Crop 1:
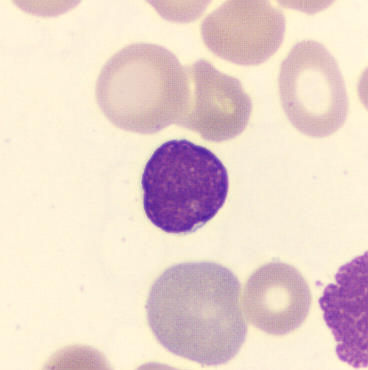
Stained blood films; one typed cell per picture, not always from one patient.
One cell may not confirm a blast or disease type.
Follicular lymphoma cell.
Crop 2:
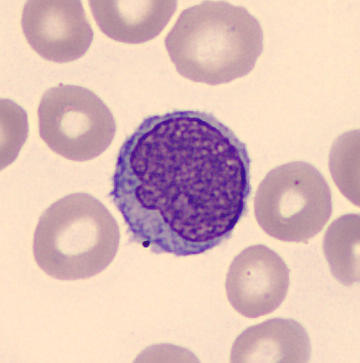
Mantle cell lymphoma cell.
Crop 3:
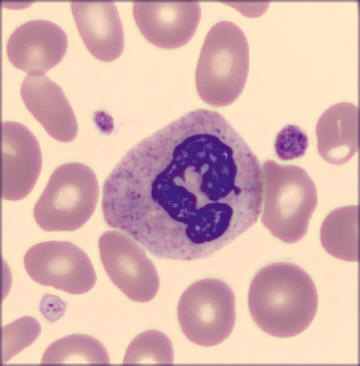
Neutrophil.